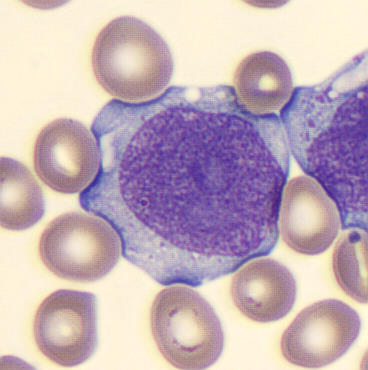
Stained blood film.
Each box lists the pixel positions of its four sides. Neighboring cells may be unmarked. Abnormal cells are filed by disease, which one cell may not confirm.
Monoblast: left=77, top=77, right=289, bottom=287
Monoblast: left=279, top=44, right=368, bottom=252